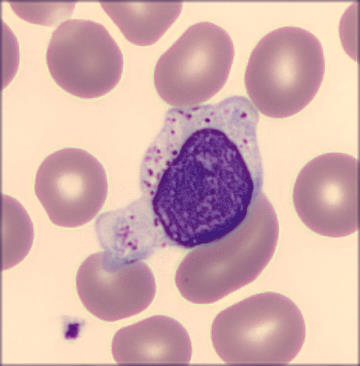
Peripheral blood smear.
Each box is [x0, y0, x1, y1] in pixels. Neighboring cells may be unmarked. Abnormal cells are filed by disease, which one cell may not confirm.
[139, 99, 264, 249]: large granular lymphocyte